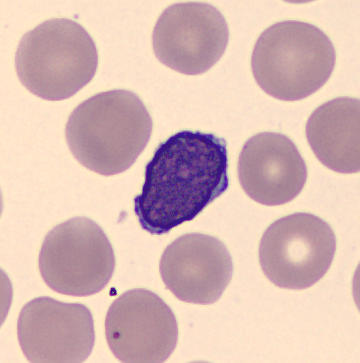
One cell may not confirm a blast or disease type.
Microscope photo of a blood film.
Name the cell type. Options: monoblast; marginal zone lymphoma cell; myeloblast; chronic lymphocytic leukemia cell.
The cell is a chronic lymphocytic leukemia cell.